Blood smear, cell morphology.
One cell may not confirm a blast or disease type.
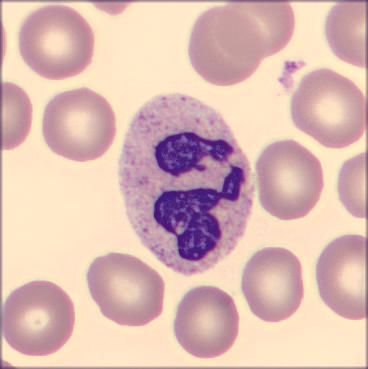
The cell is a neutrophil.